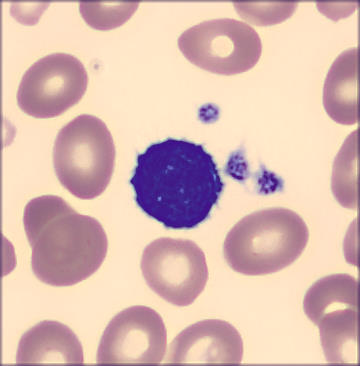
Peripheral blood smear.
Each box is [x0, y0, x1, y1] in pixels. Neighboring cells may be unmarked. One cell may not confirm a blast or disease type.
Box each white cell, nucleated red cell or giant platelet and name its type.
Lymphocyte: [128, 135, 223, 229]